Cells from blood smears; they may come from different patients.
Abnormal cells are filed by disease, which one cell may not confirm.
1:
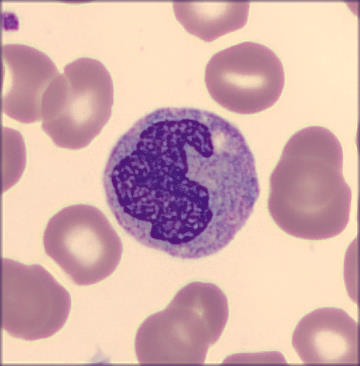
Monocyte.
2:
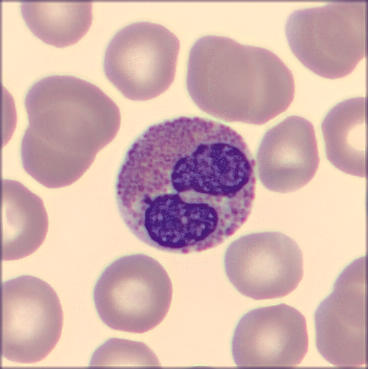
Eosinophil.
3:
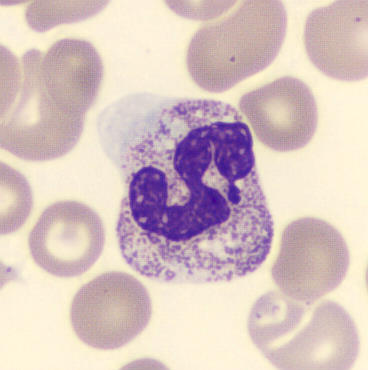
Neutrophil.